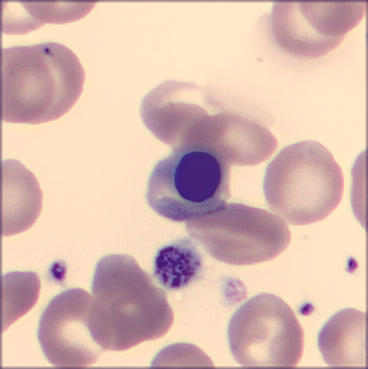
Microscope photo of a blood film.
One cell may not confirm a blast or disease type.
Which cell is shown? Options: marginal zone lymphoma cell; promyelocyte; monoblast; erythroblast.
This is an erythroblast.